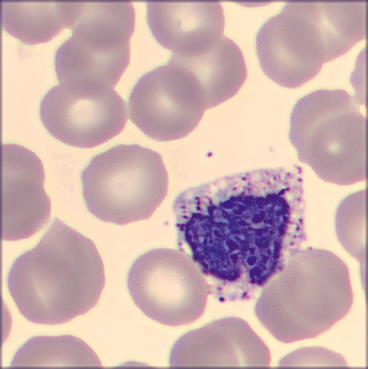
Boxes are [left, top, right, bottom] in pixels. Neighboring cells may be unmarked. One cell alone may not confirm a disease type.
Microscope photo of a blood film.
[173, 163, 305, 300]: basophil